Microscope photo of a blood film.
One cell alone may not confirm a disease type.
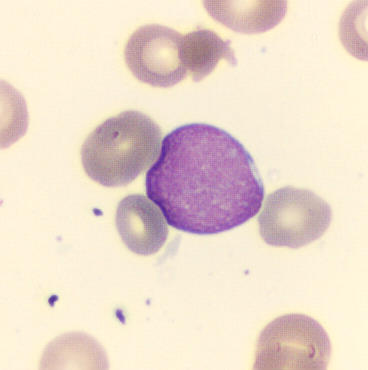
Cell type: lymphoblast.